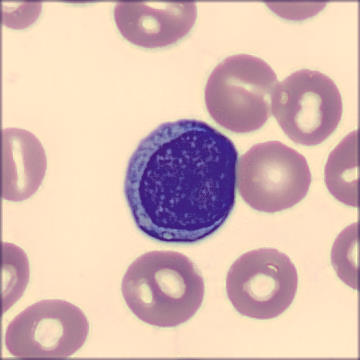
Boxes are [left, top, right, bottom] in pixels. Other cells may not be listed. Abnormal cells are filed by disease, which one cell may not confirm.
Stained blood film.
Lymphocyte: [123, 117, 240, 244]